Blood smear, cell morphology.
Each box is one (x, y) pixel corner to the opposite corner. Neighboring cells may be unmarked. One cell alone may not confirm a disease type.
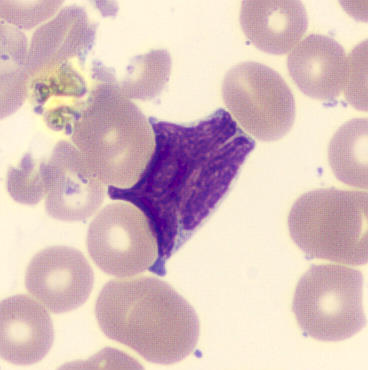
Follicular lymphoma cell: (129, 106) to (256, 276)